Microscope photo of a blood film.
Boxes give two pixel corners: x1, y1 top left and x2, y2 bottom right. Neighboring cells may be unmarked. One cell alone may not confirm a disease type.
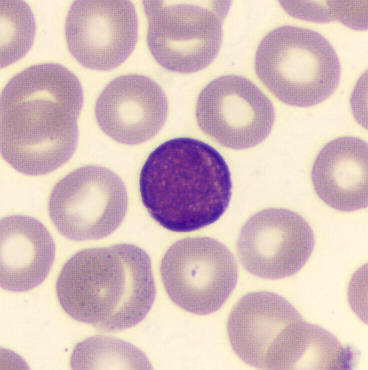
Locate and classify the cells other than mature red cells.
Lymphocyte: x1=137 y1=134 x2=234 y2=233